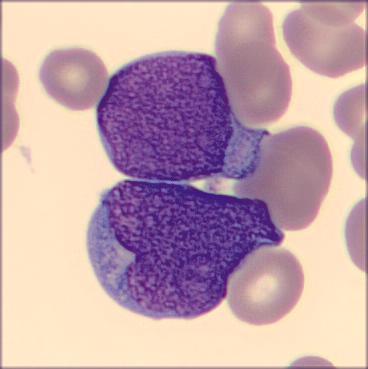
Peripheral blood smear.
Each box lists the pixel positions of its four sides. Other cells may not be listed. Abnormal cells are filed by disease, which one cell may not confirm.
Undifferentiated blast: left=77, top=41, right=283, bottom=171
Myeloblast: left=84, top=171, right=279, bottom=321